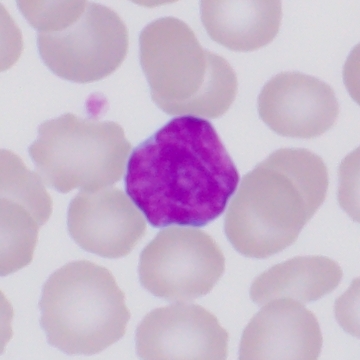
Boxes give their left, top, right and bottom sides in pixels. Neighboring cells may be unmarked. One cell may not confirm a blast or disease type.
Peripheral blood smear.
Follicular lymphoma cell: left=125, top=114, right=238, bottom=228